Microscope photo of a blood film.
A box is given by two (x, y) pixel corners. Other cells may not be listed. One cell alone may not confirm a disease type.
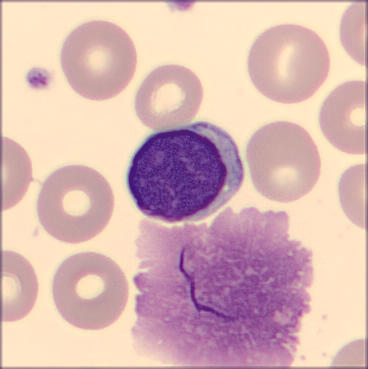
(122, 215)-(328, 369): lysed cell
(125, 119)-(244, 223): chronic lymphocytic leukemia cell